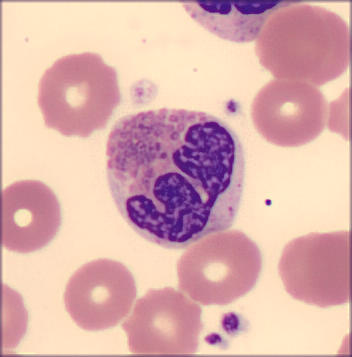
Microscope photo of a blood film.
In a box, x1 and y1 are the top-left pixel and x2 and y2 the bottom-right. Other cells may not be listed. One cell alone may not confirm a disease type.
Eosinophil: x1=104 y1=102 x2=247 y2=249
Eosinophil: x1=169 y1=0 x2=312 y2=42